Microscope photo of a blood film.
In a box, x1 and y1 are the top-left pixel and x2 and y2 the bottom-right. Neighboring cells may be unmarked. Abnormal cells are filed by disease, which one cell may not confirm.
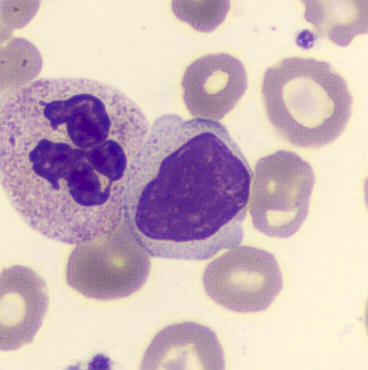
Neutrophil: x1=0 y1=72 x2=122 y2=234
Lymphocyte: x1=125 y1=112 x2=254 y2=261